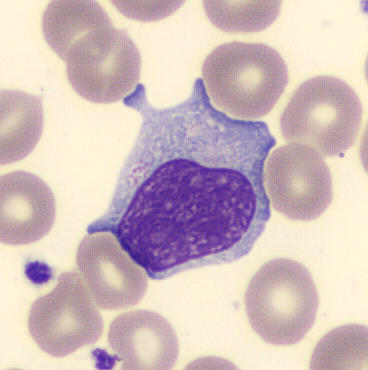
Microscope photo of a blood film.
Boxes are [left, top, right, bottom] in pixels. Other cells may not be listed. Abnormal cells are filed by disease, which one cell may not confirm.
Hyperbasophilic/activated lymphocyte: [95, 81, 277, 279]